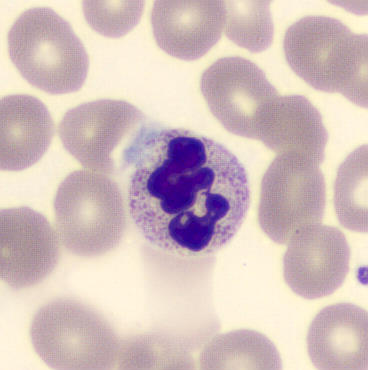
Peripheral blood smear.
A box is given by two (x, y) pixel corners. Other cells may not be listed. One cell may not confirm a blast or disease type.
Neutrophil: (126, 122)-(252, 282)